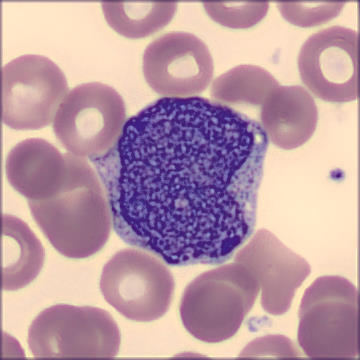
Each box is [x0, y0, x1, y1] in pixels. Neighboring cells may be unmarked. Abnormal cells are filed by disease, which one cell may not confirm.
Blood smear, cell morphology.
[100, 97, 266, 267]: acute promyelocytic leukemia (AML-M3) cell